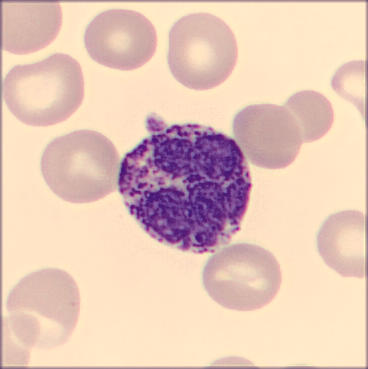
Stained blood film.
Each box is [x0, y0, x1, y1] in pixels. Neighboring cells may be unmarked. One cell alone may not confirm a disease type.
[116, 116, 254, 256]: basophil